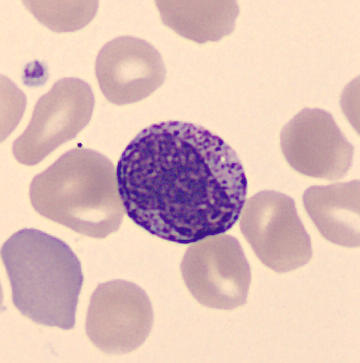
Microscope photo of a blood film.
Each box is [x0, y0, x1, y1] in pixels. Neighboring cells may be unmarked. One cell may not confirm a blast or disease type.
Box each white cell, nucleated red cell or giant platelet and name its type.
Myelocyte: [114, 118, 249, 245]